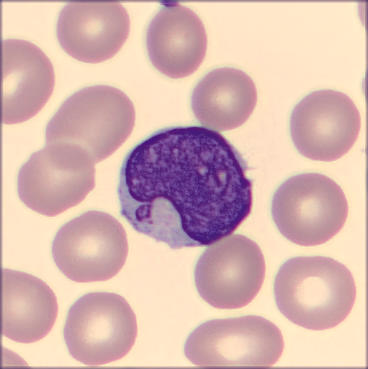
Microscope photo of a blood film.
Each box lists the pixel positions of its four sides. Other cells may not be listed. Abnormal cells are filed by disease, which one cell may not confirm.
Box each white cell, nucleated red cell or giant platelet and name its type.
Lymphocyte: left=115, top=123, right=254, bottom=251